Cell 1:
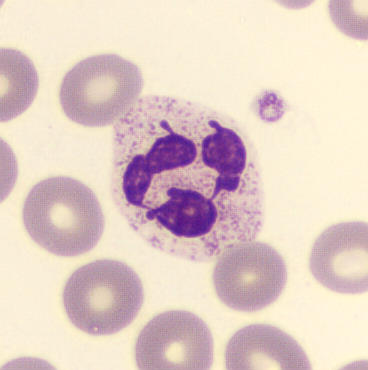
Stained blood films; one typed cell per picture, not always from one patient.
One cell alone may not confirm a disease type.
Neutrophil.
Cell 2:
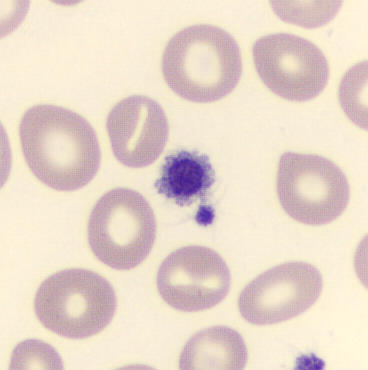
Giant platelet.
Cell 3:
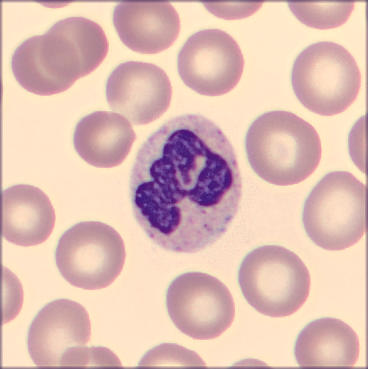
Neutrophil.